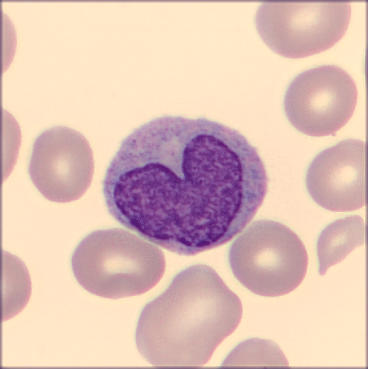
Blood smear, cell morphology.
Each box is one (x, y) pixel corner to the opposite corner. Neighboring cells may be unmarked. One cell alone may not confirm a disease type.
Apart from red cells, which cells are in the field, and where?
Monocyte: (101, 114) to (267, 258)